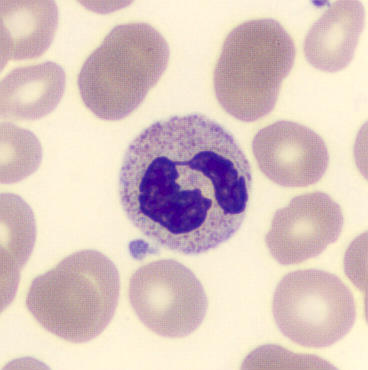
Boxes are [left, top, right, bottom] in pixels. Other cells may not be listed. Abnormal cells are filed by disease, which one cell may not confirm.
Microscope photo of a blood film.
[117, 109, 255, 257]: neutrophil